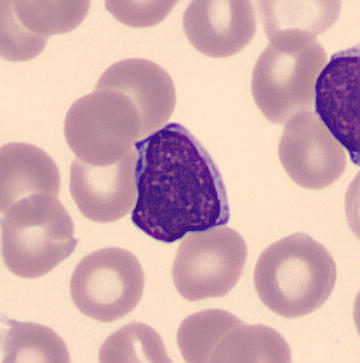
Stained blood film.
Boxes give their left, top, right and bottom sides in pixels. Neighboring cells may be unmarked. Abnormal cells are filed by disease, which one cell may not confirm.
left=128, top=121, right=229, bottom=243: chronic lymphocytic leukemia cell